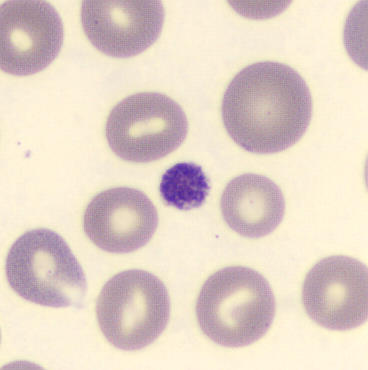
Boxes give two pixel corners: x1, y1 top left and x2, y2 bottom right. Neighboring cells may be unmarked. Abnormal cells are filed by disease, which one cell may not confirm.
Stained blood film.
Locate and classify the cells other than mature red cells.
Giant platelet: x1=151 y1=147 x2=209 y2=205